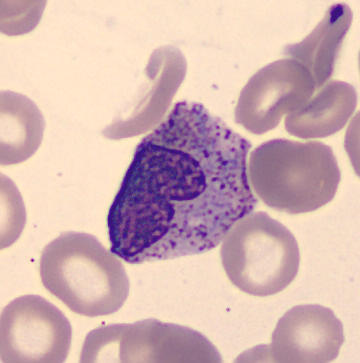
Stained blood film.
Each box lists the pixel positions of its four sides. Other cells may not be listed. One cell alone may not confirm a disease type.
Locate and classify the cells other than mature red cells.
Metamyelocyte: left=105, top=101, right=257, bottom=263